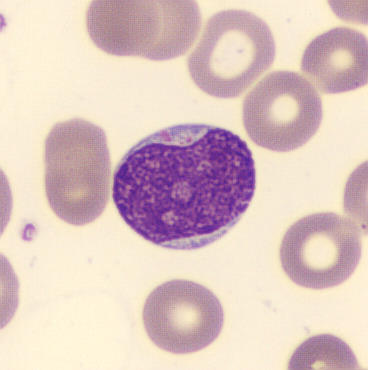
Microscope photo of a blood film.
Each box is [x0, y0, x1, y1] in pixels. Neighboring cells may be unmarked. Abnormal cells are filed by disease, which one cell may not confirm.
[111, 120, 260, 253]: undifferentiated blast